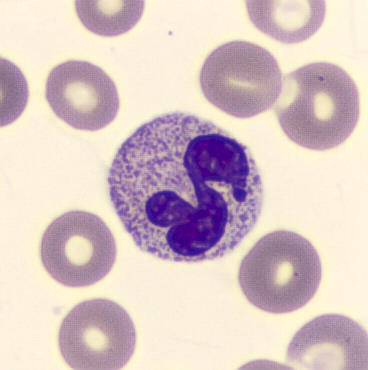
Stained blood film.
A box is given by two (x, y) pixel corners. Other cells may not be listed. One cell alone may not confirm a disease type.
Neutrophil: (105, 109)-(265, 265)